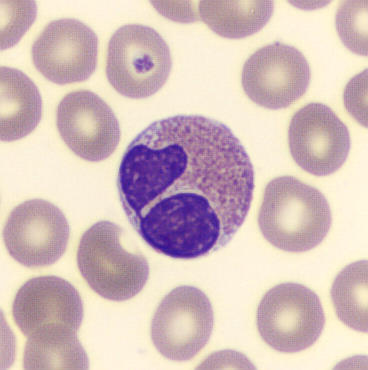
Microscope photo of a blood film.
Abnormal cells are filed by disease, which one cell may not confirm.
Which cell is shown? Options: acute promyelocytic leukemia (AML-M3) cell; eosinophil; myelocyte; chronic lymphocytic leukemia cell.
Eosinophil.